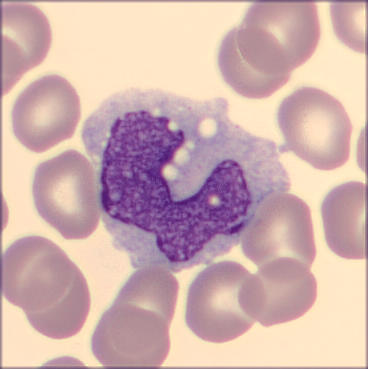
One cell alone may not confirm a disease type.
Blood smear, cell morphology.
Classified as a monocyte.